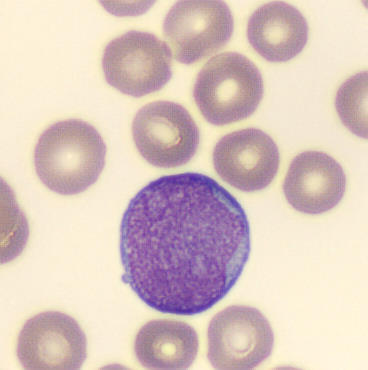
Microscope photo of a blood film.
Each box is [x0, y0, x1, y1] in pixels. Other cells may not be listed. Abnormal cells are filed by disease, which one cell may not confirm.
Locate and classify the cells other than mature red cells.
Undifferentiated blast: [115, 170, 254, 317]